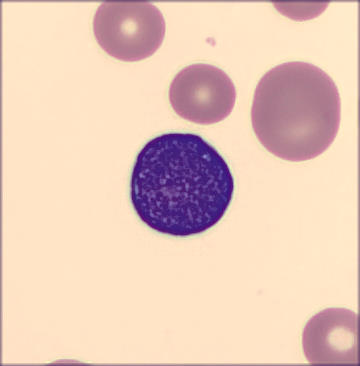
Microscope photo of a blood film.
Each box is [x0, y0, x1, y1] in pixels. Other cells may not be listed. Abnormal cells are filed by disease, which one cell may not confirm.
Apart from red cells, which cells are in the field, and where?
Lymphoblast: [126, 130, 235, 237]